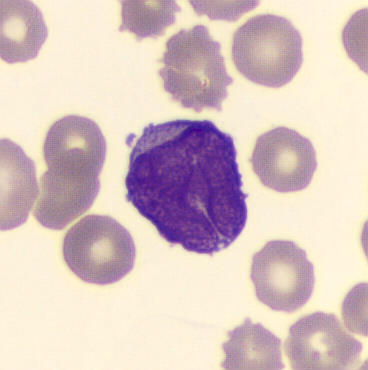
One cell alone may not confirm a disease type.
Peripheral blood smear.
Classified as an acute promyelocytic leukemia (AML-M3) cell.